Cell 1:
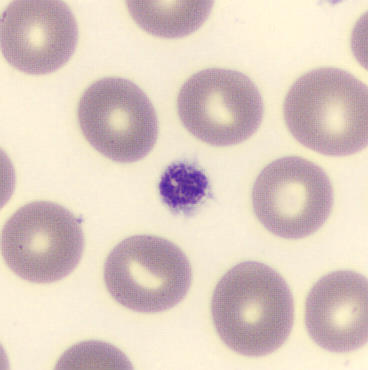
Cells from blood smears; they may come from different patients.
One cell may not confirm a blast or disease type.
Giant platelet.
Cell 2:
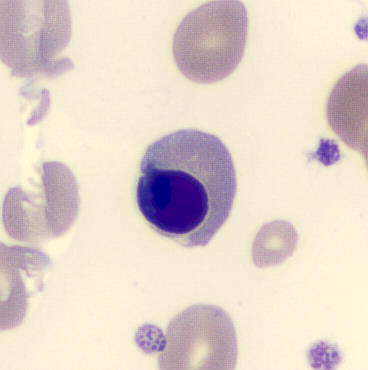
Erythroblast.